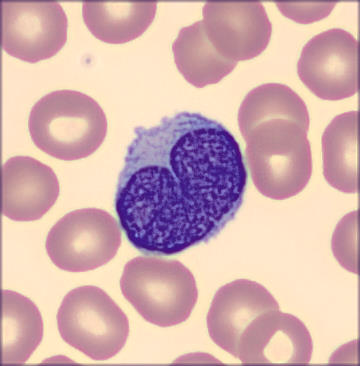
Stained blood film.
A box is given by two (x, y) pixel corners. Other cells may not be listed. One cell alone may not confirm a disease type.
(112, 106)-(248, 258): marginal zone lymphoma cell